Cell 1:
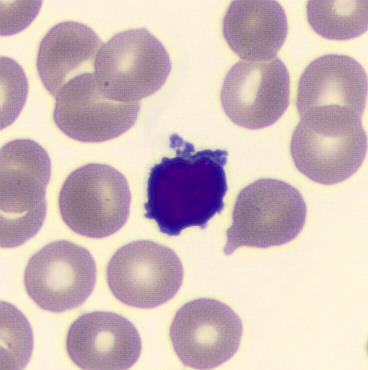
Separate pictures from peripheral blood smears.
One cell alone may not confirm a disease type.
Lymphocyte.
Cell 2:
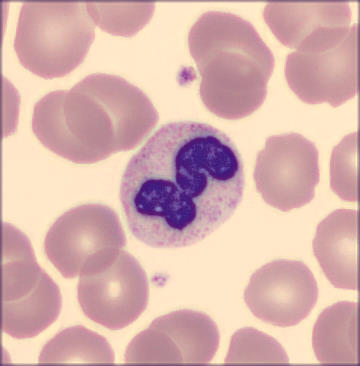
Neutrophil.